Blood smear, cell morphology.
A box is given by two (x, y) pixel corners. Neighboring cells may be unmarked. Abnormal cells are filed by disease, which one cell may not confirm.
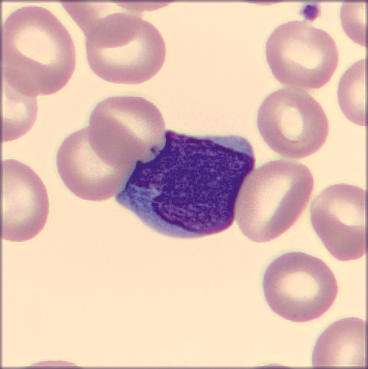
Lymphoblast: (116, 128)-(255, 240)